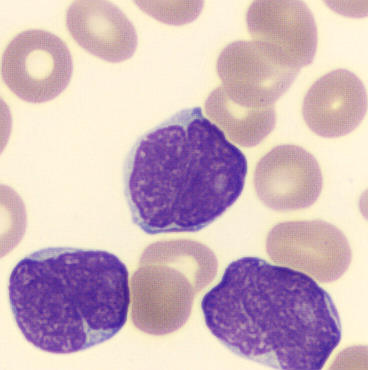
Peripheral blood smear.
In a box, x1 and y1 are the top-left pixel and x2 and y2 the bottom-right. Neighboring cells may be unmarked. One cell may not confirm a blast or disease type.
3 cells are marked: mantle cell lymphoma cell (3).
x1=6 y1=243 x2=130 y2=357: mantle cell lymphoma cell
x1=123 y1=105 x2=248 y2=238: mantle cell lymphoma cell
x1=199 y1=252 x2=341 y2=370: mantle cell lymphoma cell